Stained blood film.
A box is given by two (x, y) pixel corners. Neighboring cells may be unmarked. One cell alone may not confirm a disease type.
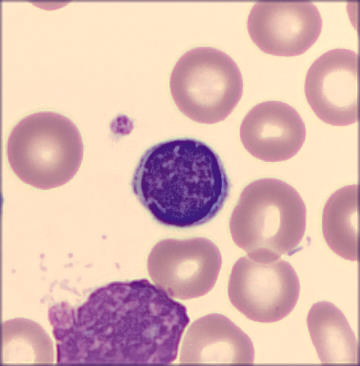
Lysed cell: (46, 259)-(188, 358)
Chronic lymphocytic leukemia cell: (133, 135)-(231, 228)